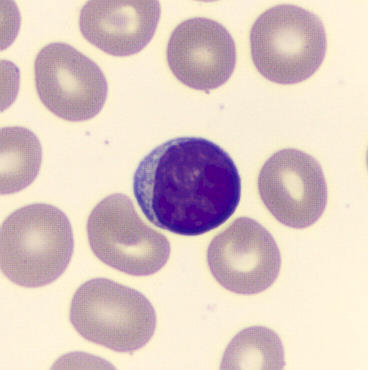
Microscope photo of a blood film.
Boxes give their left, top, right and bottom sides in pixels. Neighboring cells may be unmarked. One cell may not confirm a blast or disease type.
Chronic lymphocytic leukemia cell: left=131, top=133, right=243, bottom=237